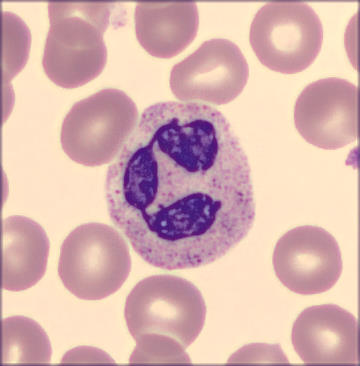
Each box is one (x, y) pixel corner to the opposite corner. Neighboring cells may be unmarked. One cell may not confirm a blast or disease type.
Blood smear, cell morphology.
Neutrophil: (103, 100) to (255, 271)